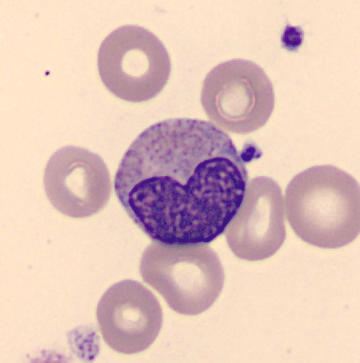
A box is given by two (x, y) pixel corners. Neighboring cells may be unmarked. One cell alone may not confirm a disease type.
Stained blood film.
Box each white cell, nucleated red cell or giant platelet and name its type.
Metamyelocyte: (112, 116)-(249, 248)